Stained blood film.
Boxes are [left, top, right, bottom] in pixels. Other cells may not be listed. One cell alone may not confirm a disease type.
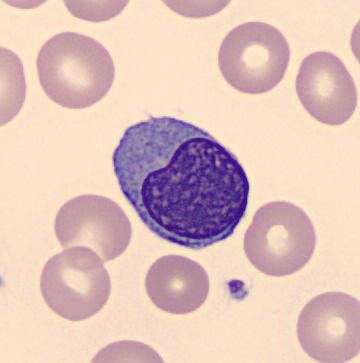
[111, 114, 250, 252]: hyperbasophilic/activated lymphocyte